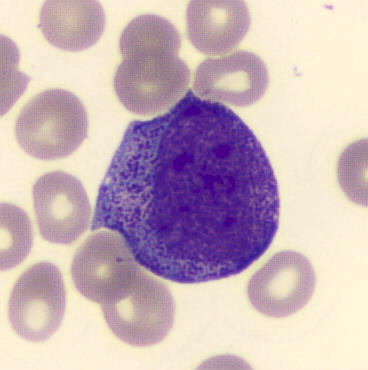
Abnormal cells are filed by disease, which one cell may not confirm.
Microscope photo of a blood film.
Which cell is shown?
Promyelocyte.